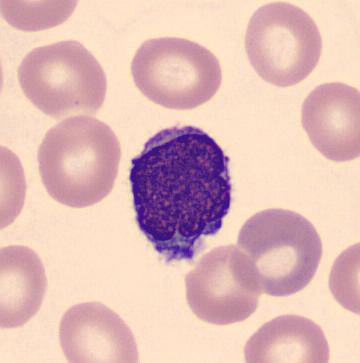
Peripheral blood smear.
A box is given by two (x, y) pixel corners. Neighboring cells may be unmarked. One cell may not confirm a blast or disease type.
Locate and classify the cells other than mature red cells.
Marginal zone lymphoma cell: (126, 121)-(233, 264)